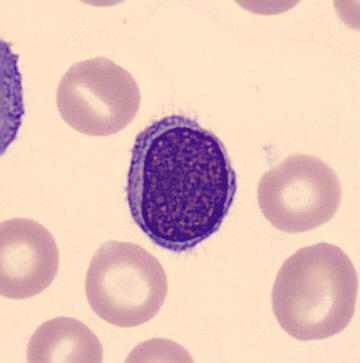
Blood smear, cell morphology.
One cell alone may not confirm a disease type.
Marginal zone lymphoma cell.